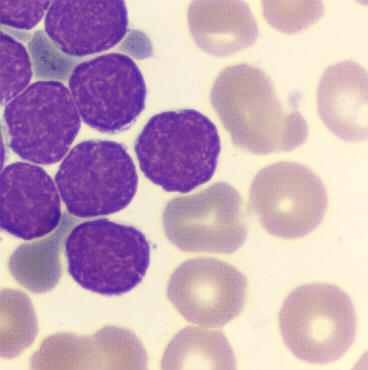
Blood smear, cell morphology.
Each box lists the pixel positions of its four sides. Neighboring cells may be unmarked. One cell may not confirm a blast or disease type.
4 cells are marked: follicular lymphoma cell (4).
Follicular lymphoma cell: left=50, top=206, right=157, bottom=305
Follicular lymphoma cell: left=52, top=127, right=130, bottom=209
Follicular lymphoma cell: left=56, top=46, right=146, bottom=103
Follicular lymphoma cell: left=132, top=105, right=222, bottom=193